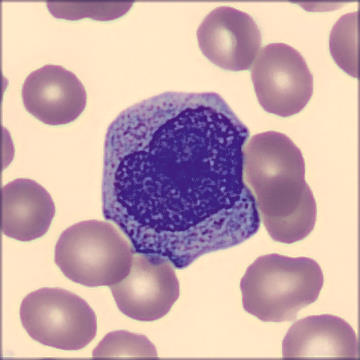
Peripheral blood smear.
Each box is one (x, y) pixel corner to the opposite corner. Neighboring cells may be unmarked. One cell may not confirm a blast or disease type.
(99, 86) to (259, 271): acute promyelocytic leukemia (AML-M3) cell